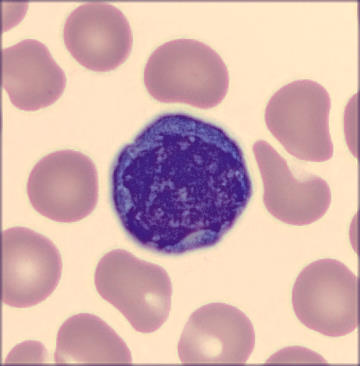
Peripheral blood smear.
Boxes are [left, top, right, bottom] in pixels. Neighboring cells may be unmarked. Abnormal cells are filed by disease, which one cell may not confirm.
[107, 111, 254, 258]: hyperbasophilic/activated lymphocyte